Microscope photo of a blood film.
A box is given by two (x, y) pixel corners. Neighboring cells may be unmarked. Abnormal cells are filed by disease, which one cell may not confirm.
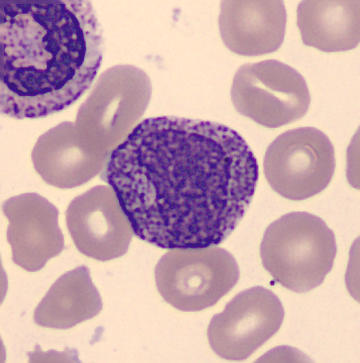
(103, 113)-(259, 252): promyelocyte